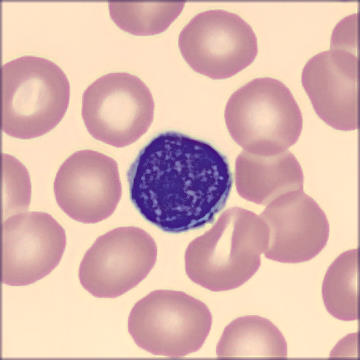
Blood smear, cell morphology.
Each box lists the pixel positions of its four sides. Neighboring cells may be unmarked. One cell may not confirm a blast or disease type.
left=126, top=130, right=233, bottom=233: chronic lymphocytic leukemia cell